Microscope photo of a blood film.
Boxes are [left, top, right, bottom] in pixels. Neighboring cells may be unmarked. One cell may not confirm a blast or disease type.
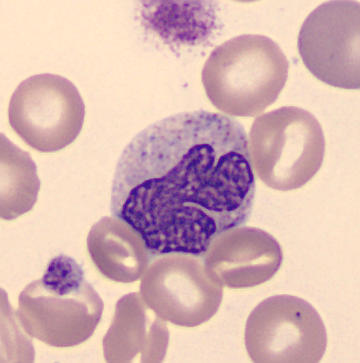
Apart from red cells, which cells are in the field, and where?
Metamyelocyte: [108, 109, 257, 257]